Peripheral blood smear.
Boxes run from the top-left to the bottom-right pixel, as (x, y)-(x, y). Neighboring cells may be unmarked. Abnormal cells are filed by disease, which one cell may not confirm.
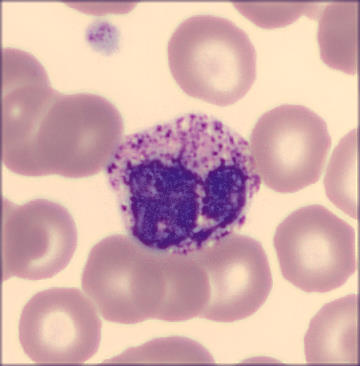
(104, 111)-(258, 257): basophil